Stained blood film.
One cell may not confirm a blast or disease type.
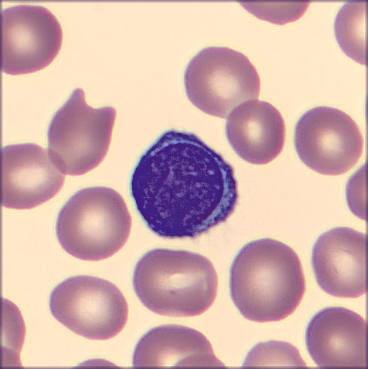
This is a lymphocyte.